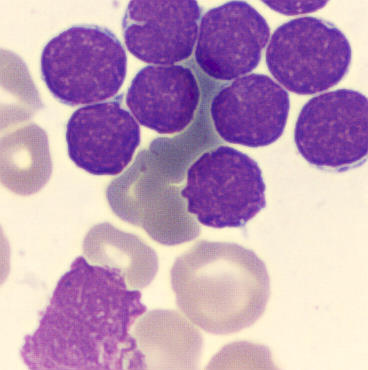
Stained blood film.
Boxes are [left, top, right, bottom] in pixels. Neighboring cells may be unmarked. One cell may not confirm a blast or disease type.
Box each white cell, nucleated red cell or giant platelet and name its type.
Follicular lymphoma cell: [5, 14, 131, 106]
Lysed cell: [25, 246, 175, 370]
Follicular lymphoma cell: [51, 89, 141, 166]
Promyelocyte: [127, 0, 197, 58]
Follicular lymphoma cell: [137, 60, 205, 135]
Follicular lymphoma cell: [184, 145, 268, 230]
Follicular lymphoma cell: [192, 0, 265, 67]
Follicular lymphoma cell: [207, 75, 314, 147]
Follicular lymphoma cell: [267, 2, 349, 99]
Follicular lymphoma cell: [296, 77, 368, 154]
10 cells are marked: follicular lymphoma cell (8), lysed cell (1) and promyelocyte (1).